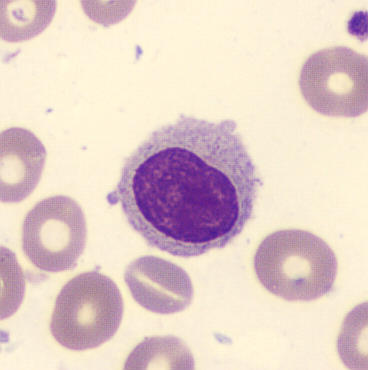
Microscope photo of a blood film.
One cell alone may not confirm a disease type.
Cell type: large granular lymphocyte.